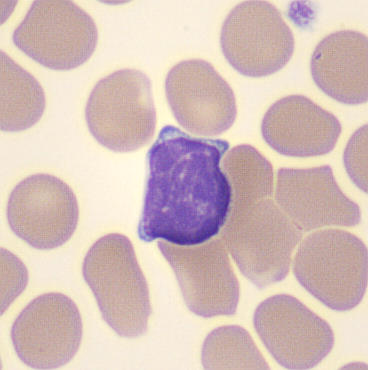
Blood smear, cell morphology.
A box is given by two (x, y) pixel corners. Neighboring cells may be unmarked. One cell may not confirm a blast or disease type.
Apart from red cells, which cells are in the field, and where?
Chronic lymphocytic leukemia cell: (134, 123)-(234, 254)